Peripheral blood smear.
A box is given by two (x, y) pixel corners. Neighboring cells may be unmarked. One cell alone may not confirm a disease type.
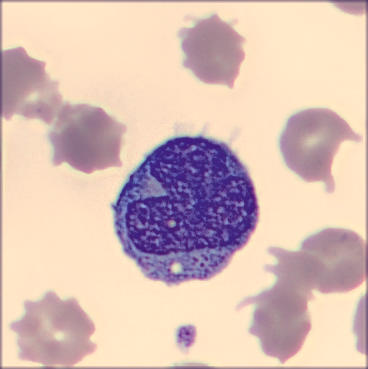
Monocyte: (109, 133)-(260, 286)